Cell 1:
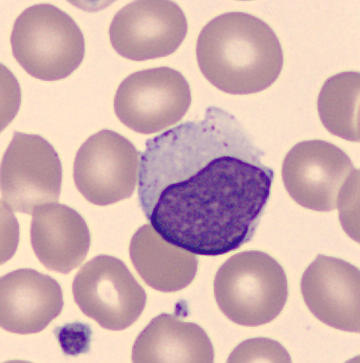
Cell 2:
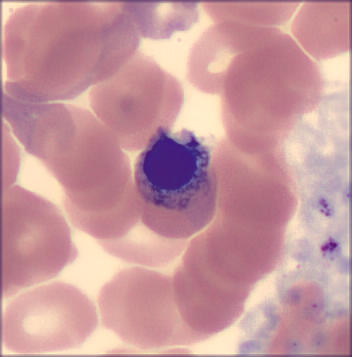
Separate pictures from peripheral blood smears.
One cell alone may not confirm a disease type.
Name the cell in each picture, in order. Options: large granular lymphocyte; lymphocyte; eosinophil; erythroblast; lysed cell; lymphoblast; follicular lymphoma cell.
Cell 1: large granular lymphocyte
Cell 2: erythroblast